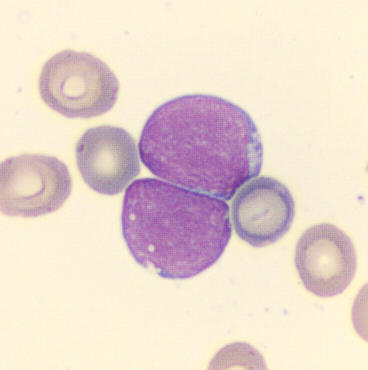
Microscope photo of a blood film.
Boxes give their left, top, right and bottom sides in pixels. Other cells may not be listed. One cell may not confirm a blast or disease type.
Lymphoblast: left=118, top=174, right=232, bottom=282
Lymphoblast: left=137, top=90, right=264, bottom=199